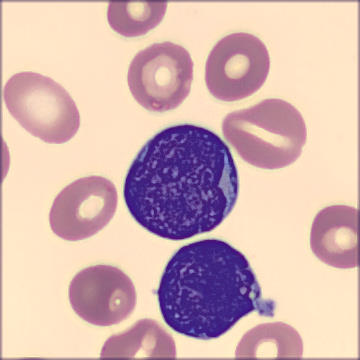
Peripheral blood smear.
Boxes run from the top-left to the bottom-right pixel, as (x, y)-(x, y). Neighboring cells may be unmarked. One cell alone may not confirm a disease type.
Lymphoblast: (122, 121)-(240, 242)
Lymphoblast: (156, 237)-(260, 341)